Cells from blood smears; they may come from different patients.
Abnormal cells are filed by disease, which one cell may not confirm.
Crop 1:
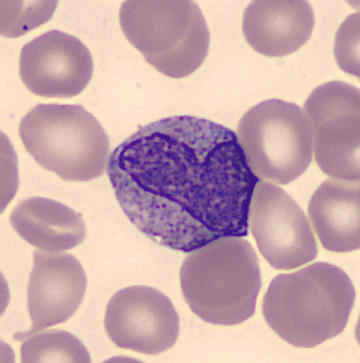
Metamyelocyte.
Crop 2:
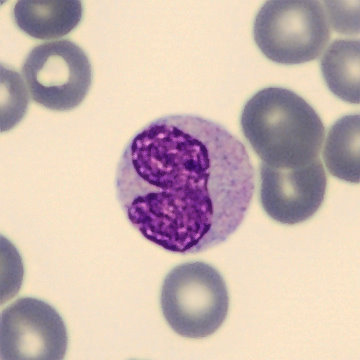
Metamyelocyte.
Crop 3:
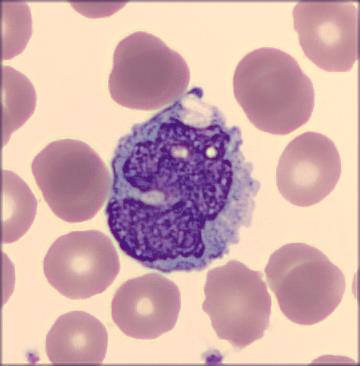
Monocyte.
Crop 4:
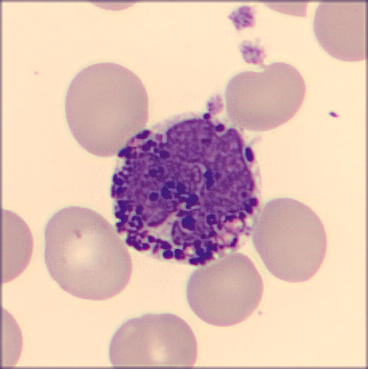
Basophil.
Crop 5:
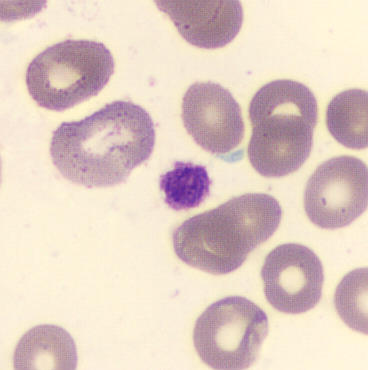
Giant platelet.
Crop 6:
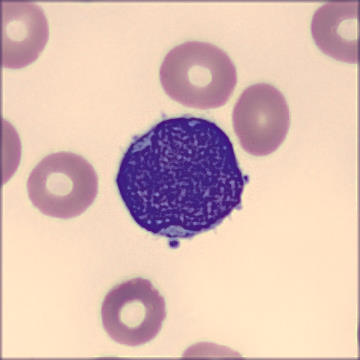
Undifferentiated blast.